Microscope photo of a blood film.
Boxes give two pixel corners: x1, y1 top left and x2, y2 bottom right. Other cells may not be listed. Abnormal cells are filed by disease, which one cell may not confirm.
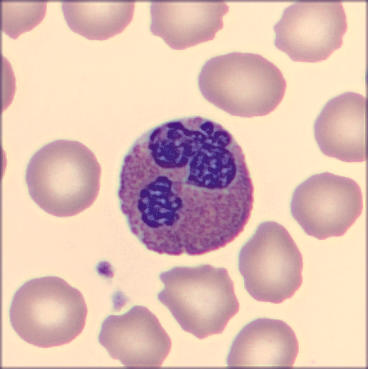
x1=115 y1=115 x2=256 y2=260: eosinophil